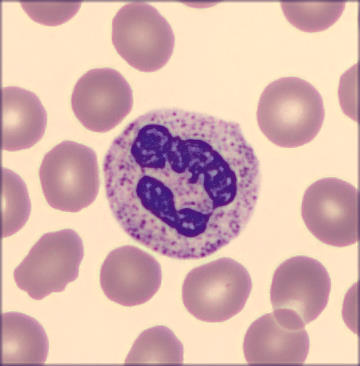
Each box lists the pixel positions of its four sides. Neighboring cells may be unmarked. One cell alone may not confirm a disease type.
Stained blood film.
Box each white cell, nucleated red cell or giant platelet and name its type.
Neutrophil: left=102, top=104, right=261, bottom=260